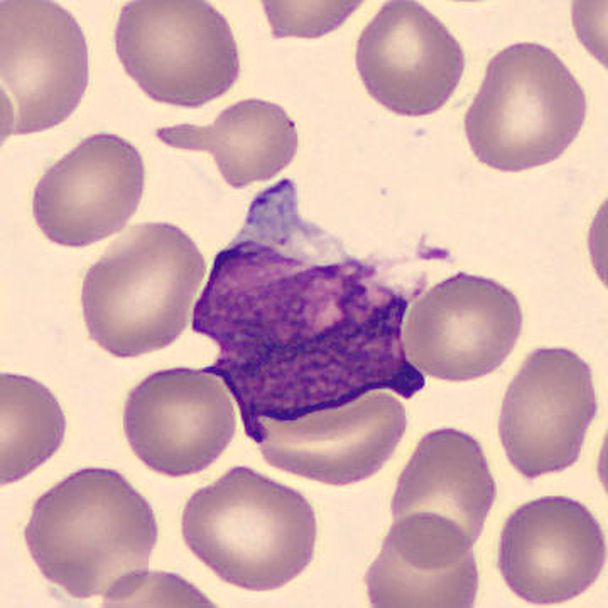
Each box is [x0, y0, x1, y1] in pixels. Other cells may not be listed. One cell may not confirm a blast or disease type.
Peripheral blood smear.
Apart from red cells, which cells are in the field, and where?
Lysed cell: [192, 179, 428, 486]